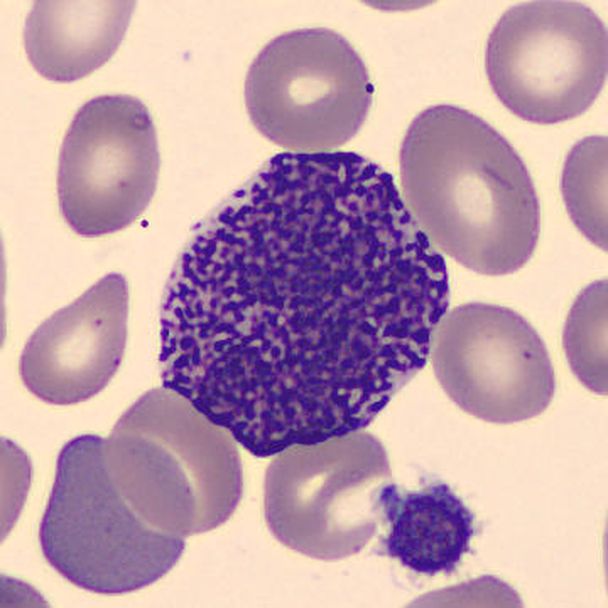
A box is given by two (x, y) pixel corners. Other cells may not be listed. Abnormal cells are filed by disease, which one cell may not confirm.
Peripheral blood smear.
(157, 143)-(450, 458): basophil
(375, 474)-(478, 576): giant platelet